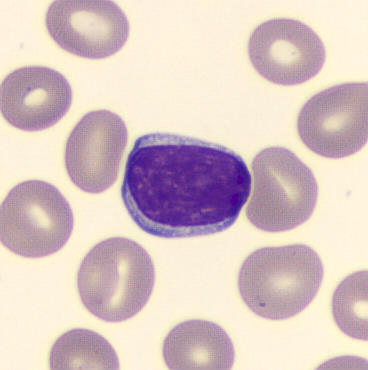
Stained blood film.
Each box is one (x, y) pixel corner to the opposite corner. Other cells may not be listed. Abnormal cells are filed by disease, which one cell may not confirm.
(119, 126) to (254, 241): chronic lymphocytic leukemia cell